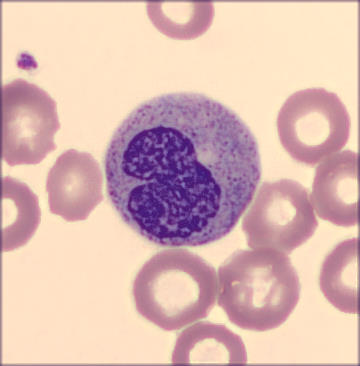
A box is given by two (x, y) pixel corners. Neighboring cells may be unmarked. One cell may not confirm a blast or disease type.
Stained blood film.
Metamyelocyte: (102, 90)-(262, 247)